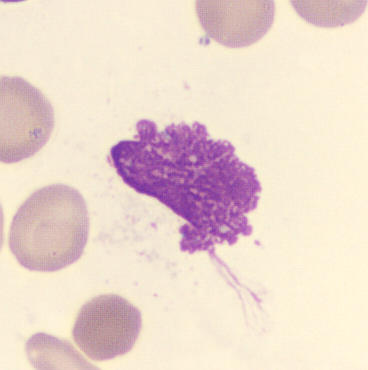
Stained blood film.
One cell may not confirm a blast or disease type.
Lysed cell.